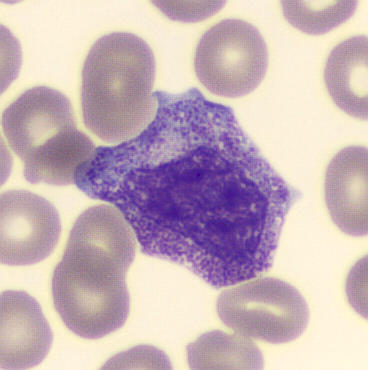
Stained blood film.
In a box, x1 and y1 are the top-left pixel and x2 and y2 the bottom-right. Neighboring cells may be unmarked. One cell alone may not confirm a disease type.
Promyelocyte: x1=79 y1=85 x2=295 y2=290